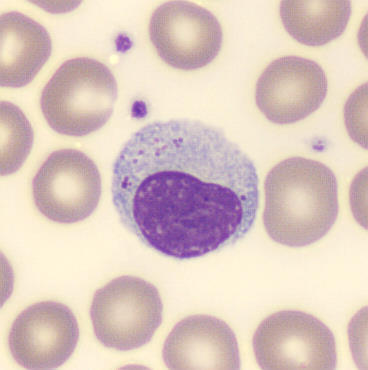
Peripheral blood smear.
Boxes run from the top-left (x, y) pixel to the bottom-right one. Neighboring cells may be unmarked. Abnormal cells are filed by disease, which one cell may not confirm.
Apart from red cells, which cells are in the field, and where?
Large granular lymphocyte: (108, 117) to (261, 263)